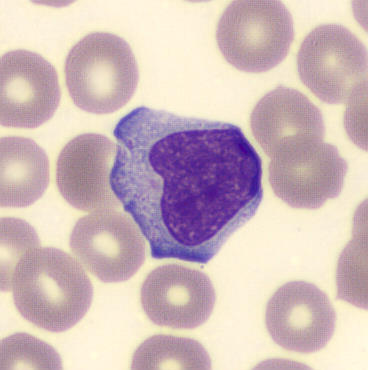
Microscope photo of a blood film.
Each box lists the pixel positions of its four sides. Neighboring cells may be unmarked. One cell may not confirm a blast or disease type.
left=108, top=103, right=264, bottom=264: hyperbasophilic/activated lymphocyte